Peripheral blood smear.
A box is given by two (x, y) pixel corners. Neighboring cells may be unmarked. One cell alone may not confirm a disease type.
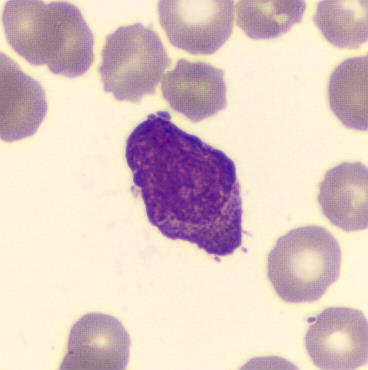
Acute promyelocytic leukemia (AML-M3) cell: (124, 108)-(245, 257)